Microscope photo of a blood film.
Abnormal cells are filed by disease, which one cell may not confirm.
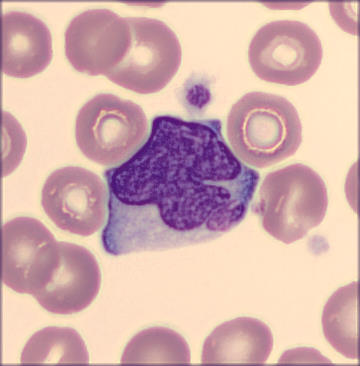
Classified as a hyperbasophilic/activated lymphocyte.